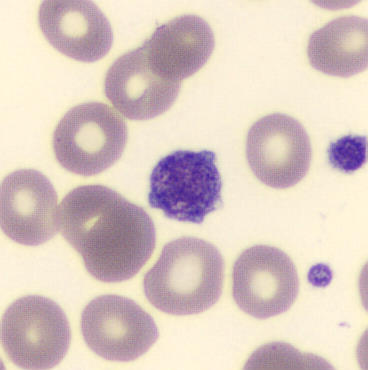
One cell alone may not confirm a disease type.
Peripheral blood smear.
Giant platelet.